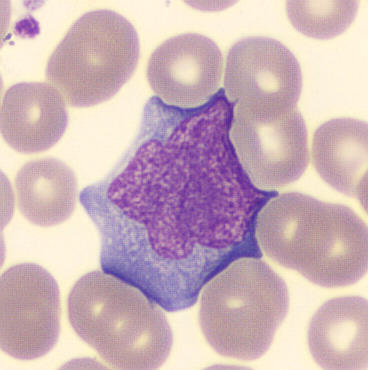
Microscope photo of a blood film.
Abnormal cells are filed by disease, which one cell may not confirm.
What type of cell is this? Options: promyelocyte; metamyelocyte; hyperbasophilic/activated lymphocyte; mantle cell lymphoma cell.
Hyperbasophilic/activated lymphocyte.